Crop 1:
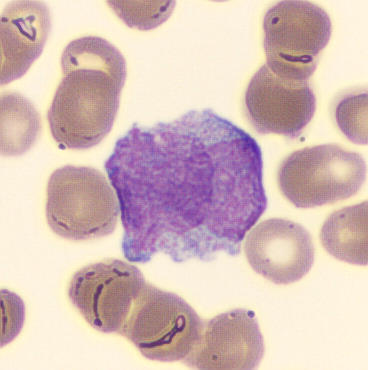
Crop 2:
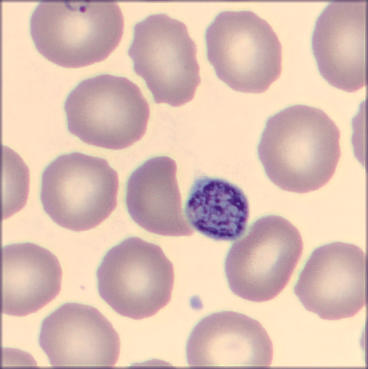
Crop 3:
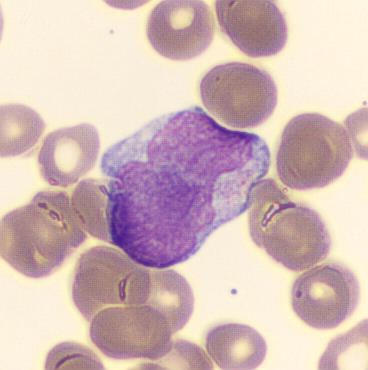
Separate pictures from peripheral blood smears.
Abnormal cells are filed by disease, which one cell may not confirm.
Crop 1: acute promyelocytic leukemia (AML-M3) cell
Crop 2: giant platelet
Crop 3: acute promyelocytic leukemia (AML-M3) cell